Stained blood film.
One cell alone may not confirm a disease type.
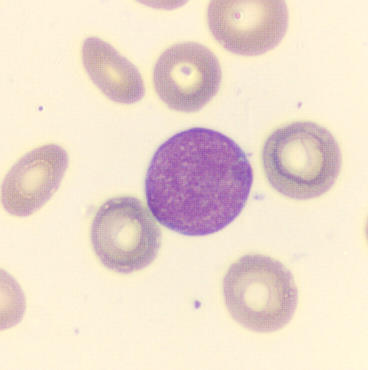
Lymphoblast.